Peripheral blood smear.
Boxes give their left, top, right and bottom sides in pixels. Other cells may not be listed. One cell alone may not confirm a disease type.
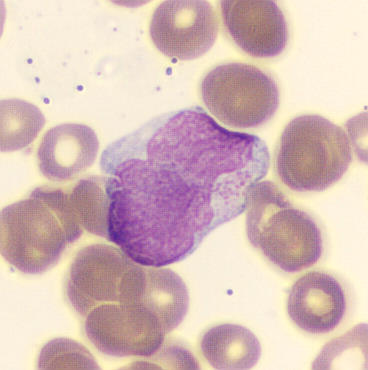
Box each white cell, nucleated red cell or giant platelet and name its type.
Acute promyelocytic leukemia (AML-M3) cell: left=97, top=106, right=270, bottom=269